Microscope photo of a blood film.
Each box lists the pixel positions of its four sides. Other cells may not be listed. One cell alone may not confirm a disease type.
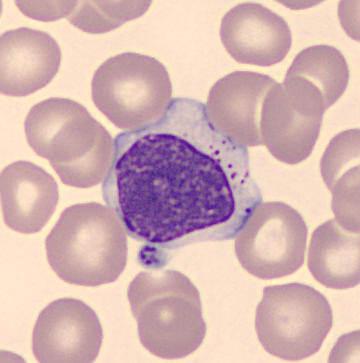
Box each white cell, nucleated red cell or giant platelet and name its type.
Large granular lymphocyte: left=101, top=98, right=258, bottom=250